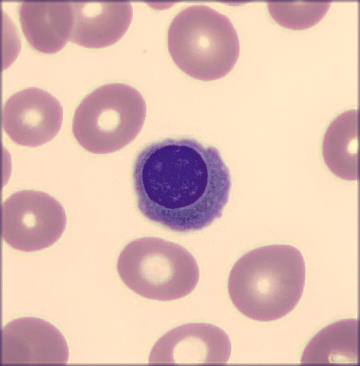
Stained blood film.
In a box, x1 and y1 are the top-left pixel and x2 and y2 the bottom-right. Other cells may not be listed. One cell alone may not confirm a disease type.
x1=131 y1=134 x2=231 y2=232: erythroblast